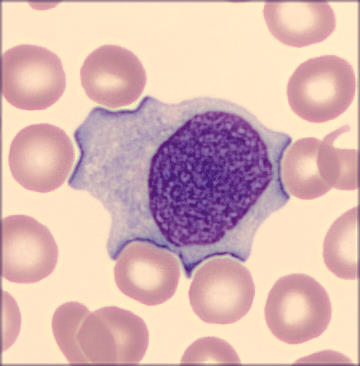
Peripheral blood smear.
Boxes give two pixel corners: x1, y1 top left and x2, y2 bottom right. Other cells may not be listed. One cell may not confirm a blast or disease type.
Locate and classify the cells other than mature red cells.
Hyperbasophilic/activated lymphocyte: x1=70 y1=42 x2=283 y2=229